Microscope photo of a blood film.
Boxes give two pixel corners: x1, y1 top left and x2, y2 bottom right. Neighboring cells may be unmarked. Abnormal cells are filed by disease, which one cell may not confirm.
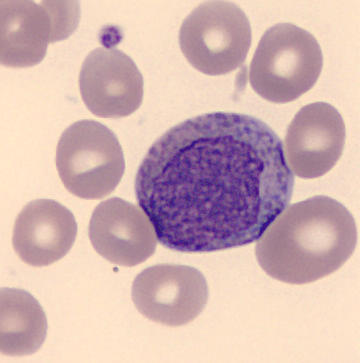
Monocyte: x1=135 y1=113 x2=295 y2=258